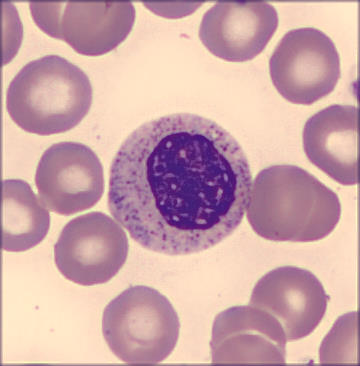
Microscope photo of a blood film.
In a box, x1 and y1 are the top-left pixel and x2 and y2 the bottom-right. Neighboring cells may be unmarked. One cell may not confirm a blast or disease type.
Myelocyte: x1=104 y1=112 x2=250 y2=258